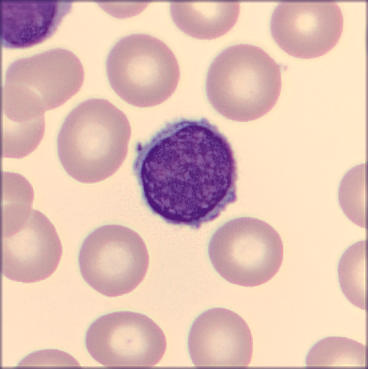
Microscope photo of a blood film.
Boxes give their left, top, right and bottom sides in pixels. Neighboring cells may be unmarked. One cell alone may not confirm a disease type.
Marginal zone lymphoma cell: left=134, top=116, right=238, bottom=228